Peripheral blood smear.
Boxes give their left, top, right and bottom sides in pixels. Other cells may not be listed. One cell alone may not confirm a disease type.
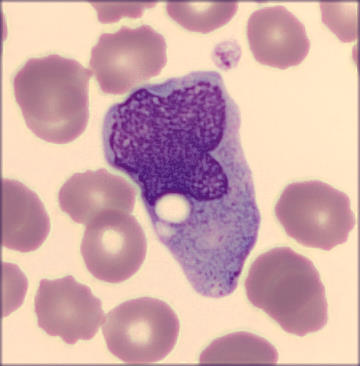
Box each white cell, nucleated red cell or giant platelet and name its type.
Monocyte: left=99, top=62, right=259, bottom=303